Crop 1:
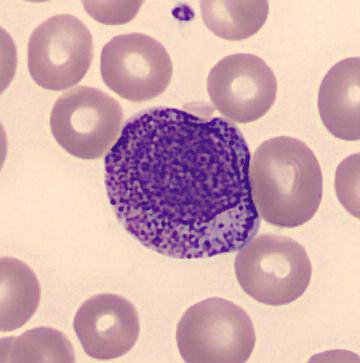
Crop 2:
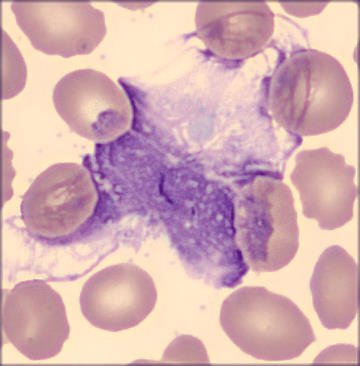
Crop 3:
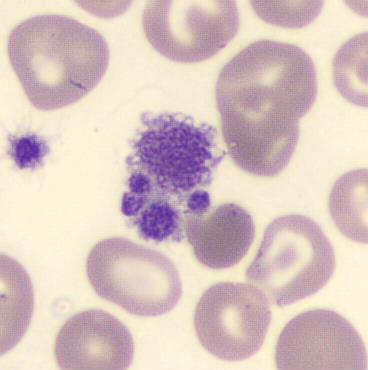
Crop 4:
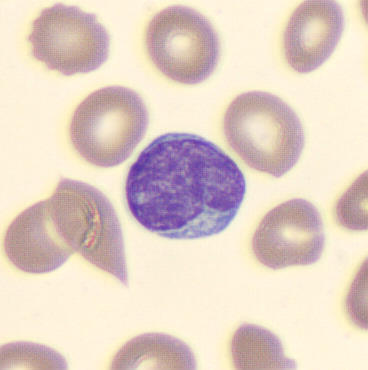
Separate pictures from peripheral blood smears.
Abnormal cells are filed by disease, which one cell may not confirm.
Crop 1: promyelocyte
Crop 2: lysed cell
Crop 3: giant platelet
Crop 4: chronic lymphocytic leukemia cell